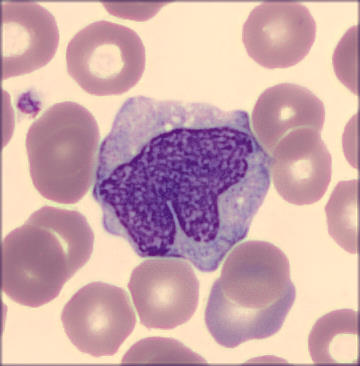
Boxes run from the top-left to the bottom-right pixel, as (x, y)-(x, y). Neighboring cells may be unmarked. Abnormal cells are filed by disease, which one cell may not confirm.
Microscope photo of a blood film.
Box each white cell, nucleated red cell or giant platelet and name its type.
Monocyte: (89, 95)-(272, 274)